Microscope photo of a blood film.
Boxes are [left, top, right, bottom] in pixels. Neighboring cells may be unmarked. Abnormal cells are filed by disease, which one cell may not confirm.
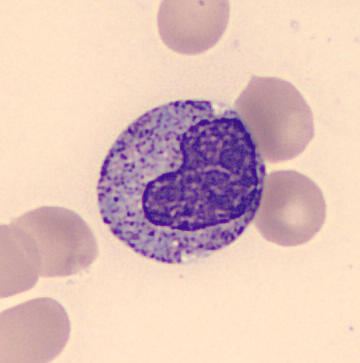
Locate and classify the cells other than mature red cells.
Metamyelocyte: [93, 96, 268, 267]